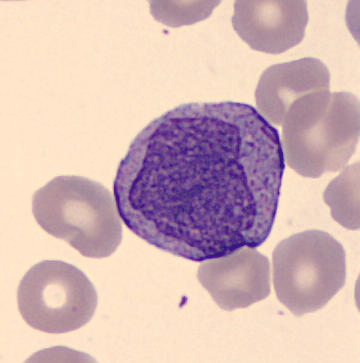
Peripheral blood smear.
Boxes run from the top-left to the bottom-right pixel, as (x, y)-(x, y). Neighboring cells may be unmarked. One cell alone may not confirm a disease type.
(113, 100)-(284, 263): acute promyelocytic leukemia (AML-M3) cell